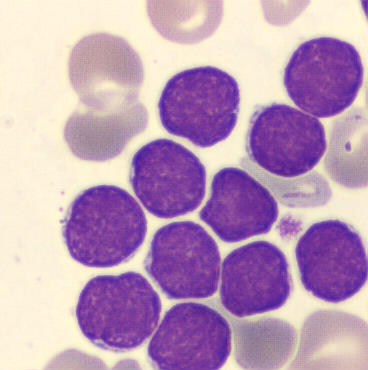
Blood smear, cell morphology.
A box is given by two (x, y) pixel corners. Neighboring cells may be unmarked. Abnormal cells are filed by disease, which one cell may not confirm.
(60, 181)-(148, 269): follicular lymphoma cell
(63, 262)-(152, 345): follicular lymphoma cell
(128, 138)-(207, 217): follicular lymphoma cell
(155, 61)-(241, 146): follicular lymphoma cell
(200, 166)-(279, 241): follicular lymphoma cell
(217, 230)-(299, 312): follicular lymphoma cell
(242, 102)-(326, 176): follicular lymphoma cell
(280, 34)-(364, 118): follicular lymphoma cell
(297, 216)-(368, 293): follicular lymphoma cell
9 cells are marked: follicular lymphoma cell (9).